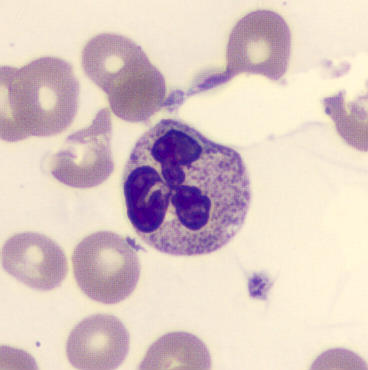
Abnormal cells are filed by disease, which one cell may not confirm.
Blood smear, cell morphology.
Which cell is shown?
The cell is a neutrophil.